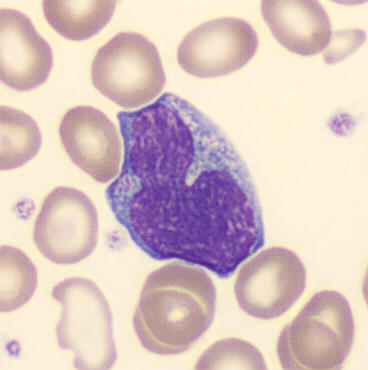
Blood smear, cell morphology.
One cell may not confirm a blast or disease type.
Cell type: hyperbasophilic/activated lymphocyte.